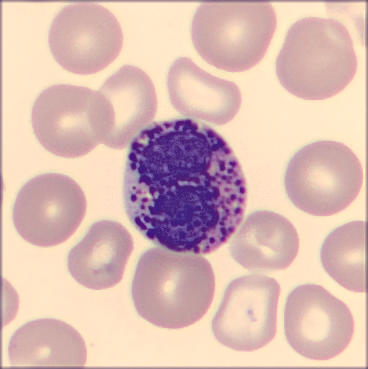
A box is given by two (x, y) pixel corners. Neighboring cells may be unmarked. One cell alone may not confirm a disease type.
Blood smear, cell morphology.
(121, 118)-(248, 256): basophil